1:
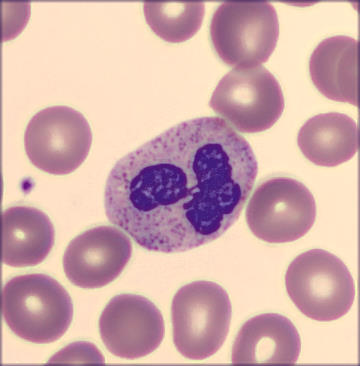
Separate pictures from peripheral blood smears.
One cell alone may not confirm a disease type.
Neutrophil.
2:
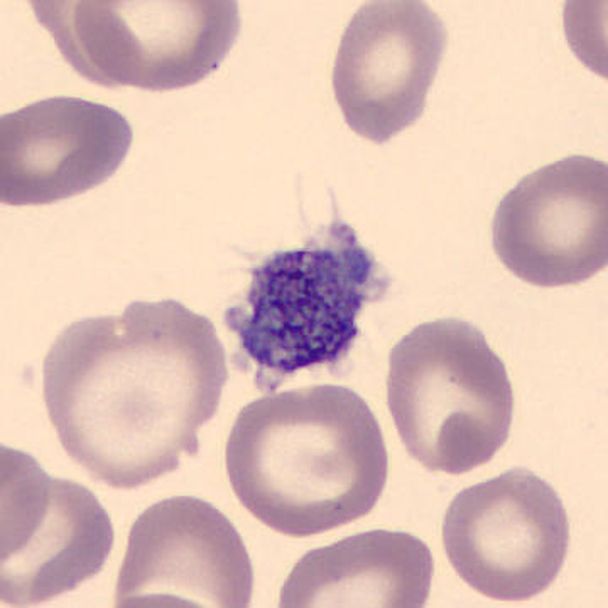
Giant platelet.